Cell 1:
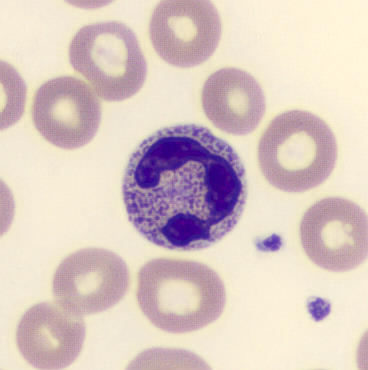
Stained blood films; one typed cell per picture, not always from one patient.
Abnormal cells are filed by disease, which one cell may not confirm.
Neutrophil.
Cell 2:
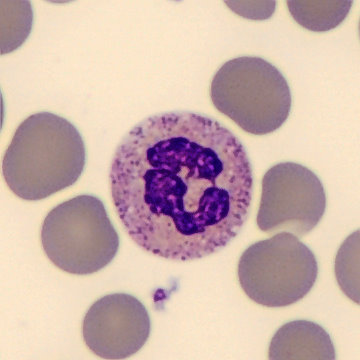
Neutrophil.